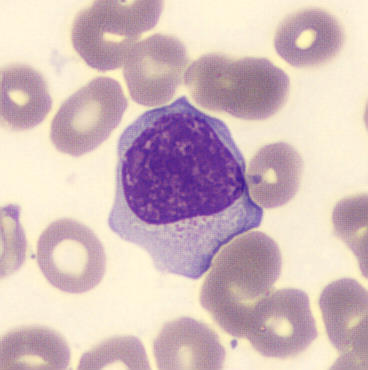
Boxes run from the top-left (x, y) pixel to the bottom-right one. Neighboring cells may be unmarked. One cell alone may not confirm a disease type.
Blood smear, cell morphology.
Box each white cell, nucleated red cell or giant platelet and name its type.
Large granular lymphocyte: (103, 91) to (258, 272)